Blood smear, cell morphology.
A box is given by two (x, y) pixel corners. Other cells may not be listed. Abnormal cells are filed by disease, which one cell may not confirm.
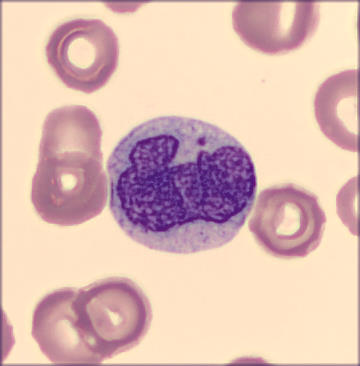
Monocyte: (104, 114)-(258, 257)